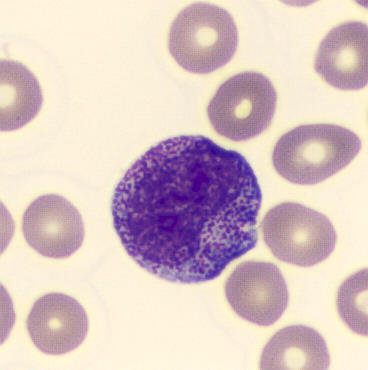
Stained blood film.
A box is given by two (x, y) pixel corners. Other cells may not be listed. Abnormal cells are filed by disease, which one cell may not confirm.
Promyelocyte: (108, 132)-(264, 287)